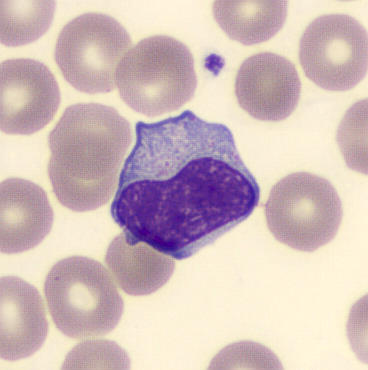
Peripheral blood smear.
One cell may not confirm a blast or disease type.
This is a hyperbasophilic/activated lymphocyte.